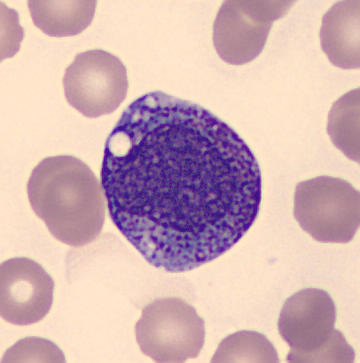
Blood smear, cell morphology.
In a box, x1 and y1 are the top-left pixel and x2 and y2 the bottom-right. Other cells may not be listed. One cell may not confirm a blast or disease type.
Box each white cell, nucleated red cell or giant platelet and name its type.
Promyelocyte: x1=99 y1=88 x2=264 y2=274